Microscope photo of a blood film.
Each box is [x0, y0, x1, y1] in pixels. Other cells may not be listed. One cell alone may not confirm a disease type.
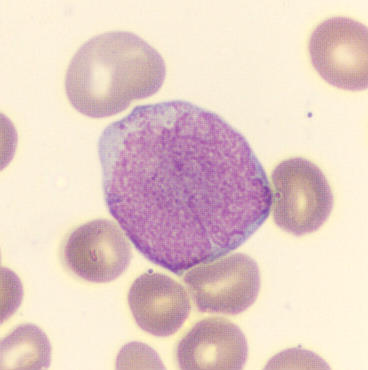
Acute promyelocytic leukemia (AML-M3) cell: [97, 98, 275, 274]